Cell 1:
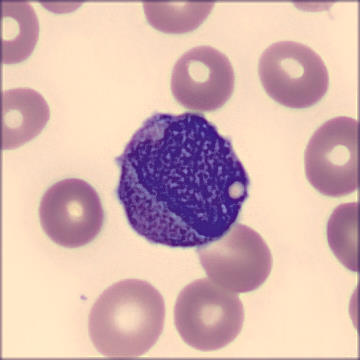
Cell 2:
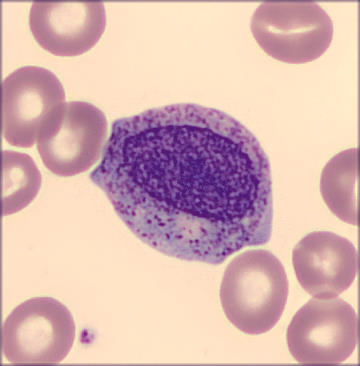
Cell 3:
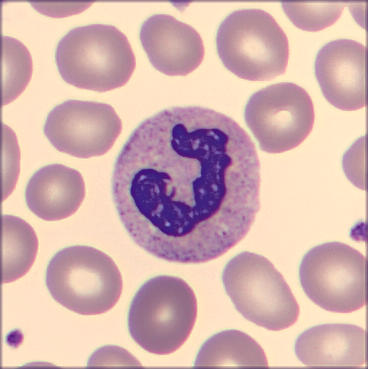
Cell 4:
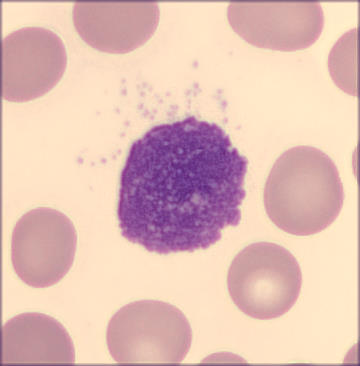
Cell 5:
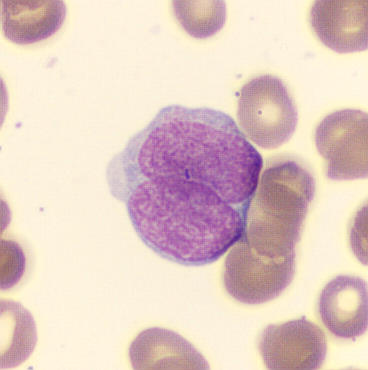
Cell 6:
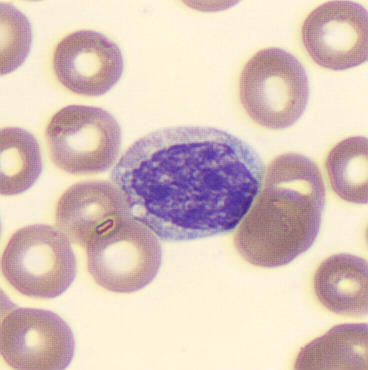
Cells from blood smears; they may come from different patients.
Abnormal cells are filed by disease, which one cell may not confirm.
Cell 1: acute promyelocytic leukemia (AML-M3) cell
Cell 2: myelocyte
Cell 3: neutrophil
Cell 4: lysed cell
Cell 5: acute promyelocytic leukemia (AML-M3) cell
Cell 6: myelocyte